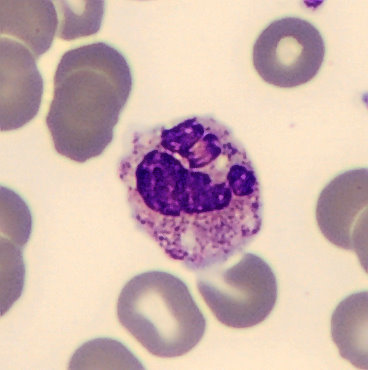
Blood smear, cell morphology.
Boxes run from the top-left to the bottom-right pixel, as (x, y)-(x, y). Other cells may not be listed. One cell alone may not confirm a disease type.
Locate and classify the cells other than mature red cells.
Neutrophil: (118, 114)-(265, 271)